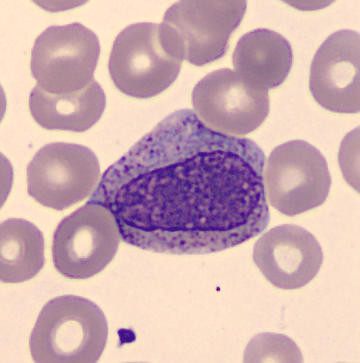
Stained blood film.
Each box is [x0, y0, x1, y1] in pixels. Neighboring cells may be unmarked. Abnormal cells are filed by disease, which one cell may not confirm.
[93, 109, 272, 257]: myelocyte